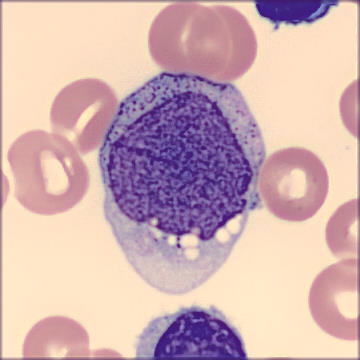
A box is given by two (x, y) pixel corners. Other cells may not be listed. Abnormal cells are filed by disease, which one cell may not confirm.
Blood smear, cell morphology.
Monoblast: (97, 61)-(268, 298)